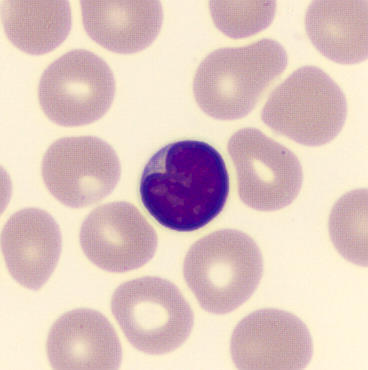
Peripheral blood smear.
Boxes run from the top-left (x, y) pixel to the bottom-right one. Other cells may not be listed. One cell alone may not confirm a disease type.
Follicular lymphoma cell: (137, 135) to (231, 232)